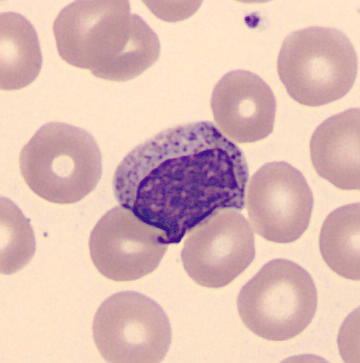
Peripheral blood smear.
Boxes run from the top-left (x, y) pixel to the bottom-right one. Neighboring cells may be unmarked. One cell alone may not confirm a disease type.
(112, 119) to (249, 245): myelocyte